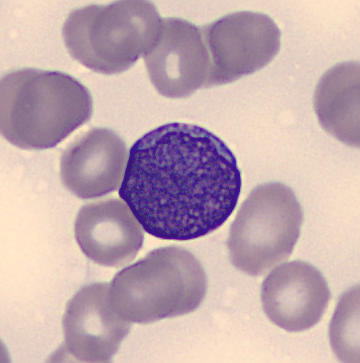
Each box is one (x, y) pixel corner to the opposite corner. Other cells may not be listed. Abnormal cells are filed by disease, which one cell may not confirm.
Microscope photo of a blood film.
(118, 118) to (243, 242): monoblast